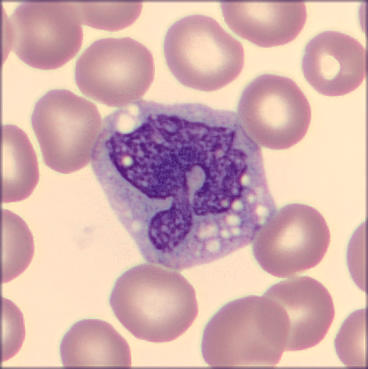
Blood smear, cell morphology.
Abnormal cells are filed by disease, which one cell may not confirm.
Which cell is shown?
Monocyte.